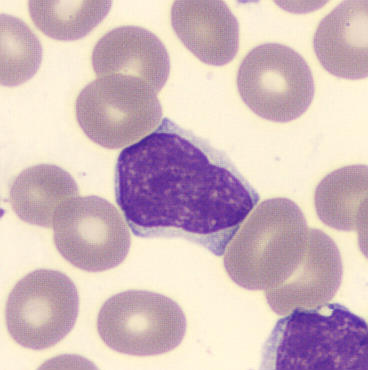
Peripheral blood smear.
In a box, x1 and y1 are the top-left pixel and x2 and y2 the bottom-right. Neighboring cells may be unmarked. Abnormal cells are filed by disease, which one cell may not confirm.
x1=111 y1=117 x2=259 y2=257: chronic lymphocytic leukemia cell